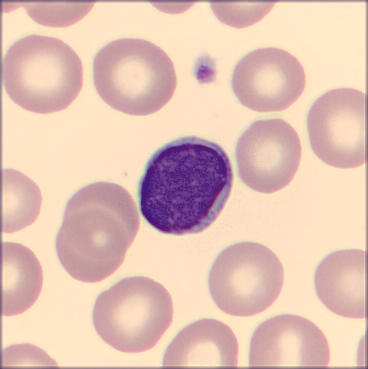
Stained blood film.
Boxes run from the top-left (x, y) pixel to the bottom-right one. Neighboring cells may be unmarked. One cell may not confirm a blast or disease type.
(136, 134) to (233, 235): lymphocyte